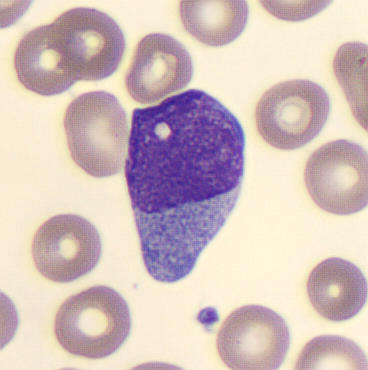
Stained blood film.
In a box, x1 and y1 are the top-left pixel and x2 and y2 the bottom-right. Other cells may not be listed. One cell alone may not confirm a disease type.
Myeloblast: x1=121 y1=85 x2=252 y2=288